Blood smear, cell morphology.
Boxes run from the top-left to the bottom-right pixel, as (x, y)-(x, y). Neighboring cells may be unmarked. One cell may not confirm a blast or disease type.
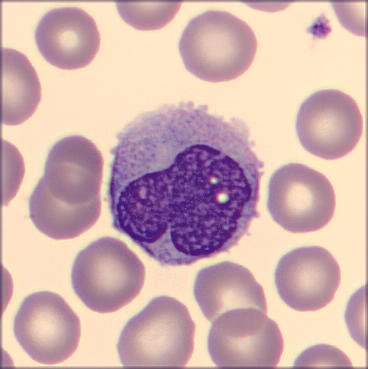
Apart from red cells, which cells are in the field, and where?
Monocyte: (103, 102)-(262, 269)